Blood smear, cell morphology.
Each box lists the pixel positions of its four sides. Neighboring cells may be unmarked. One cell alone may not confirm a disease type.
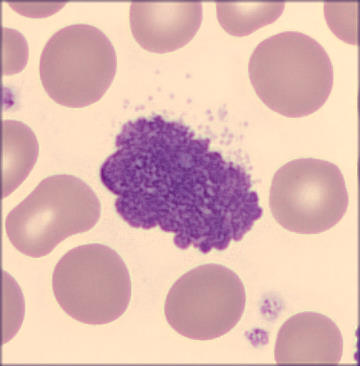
left=97, top=114, right=258, bottom=254: lysed cell